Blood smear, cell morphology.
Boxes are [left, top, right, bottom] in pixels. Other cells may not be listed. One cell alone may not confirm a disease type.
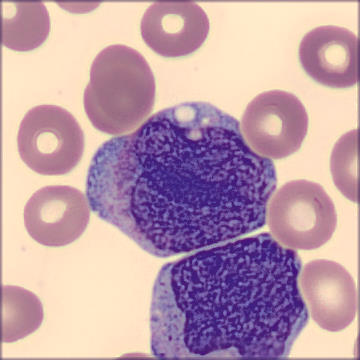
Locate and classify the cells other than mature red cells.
Acute promyelocytic leukemia (AML-M3) cell: [84, 99, 279, 261]
Acute promyelocytic leukemia (AML-M3) cell: [137, 246, 303, 360]